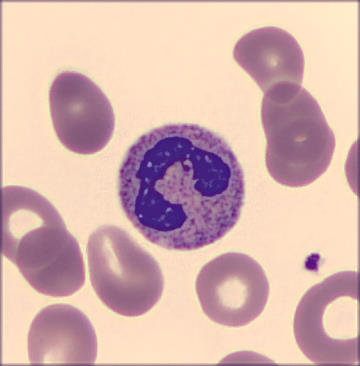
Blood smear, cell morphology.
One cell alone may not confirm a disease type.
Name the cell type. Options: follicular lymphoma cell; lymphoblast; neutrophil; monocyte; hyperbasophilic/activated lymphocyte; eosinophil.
The cell is a neutrophil.